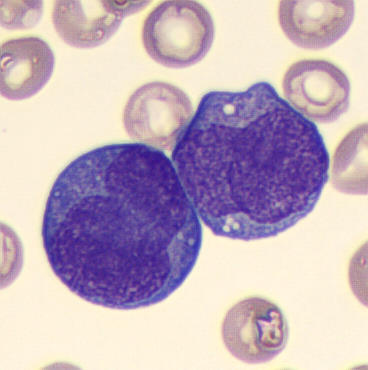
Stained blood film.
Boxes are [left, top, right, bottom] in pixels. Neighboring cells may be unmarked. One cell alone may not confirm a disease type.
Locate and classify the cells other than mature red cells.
Acute promyelocytic leukemia (AML-M3) cell: [38, 137, 207, 313]
Acute promyelocytic leukemia (AML-M3) cell: [169, 79, 334, 244]